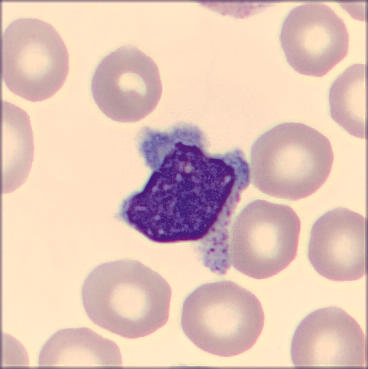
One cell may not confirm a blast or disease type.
Microscope photo of a blood film.
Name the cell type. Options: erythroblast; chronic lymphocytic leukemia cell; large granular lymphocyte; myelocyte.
Large granular lymphocyte.